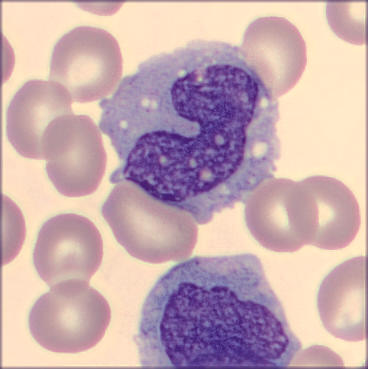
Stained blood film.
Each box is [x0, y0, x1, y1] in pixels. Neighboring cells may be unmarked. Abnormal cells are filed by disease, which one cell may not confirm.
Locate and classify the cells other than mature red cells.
Monocyte: [98, 38, 282, 225]
Monocyte: [120, 244, 326, 369]